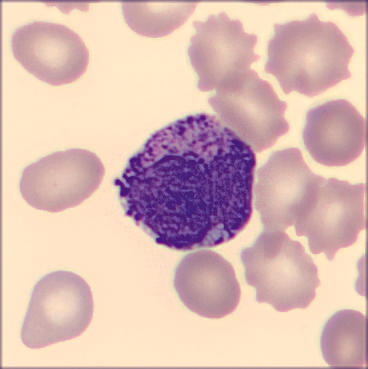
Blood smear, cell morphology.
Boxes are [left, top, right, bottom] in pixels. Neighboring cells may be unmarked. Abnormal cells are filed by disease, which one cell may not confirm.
Basophil: [115, 110, 257, 252]